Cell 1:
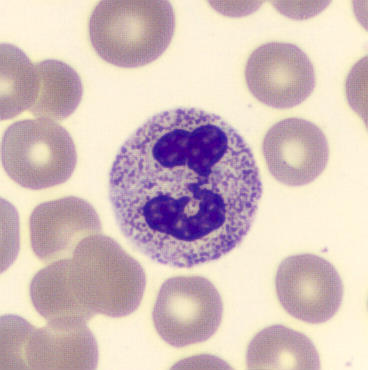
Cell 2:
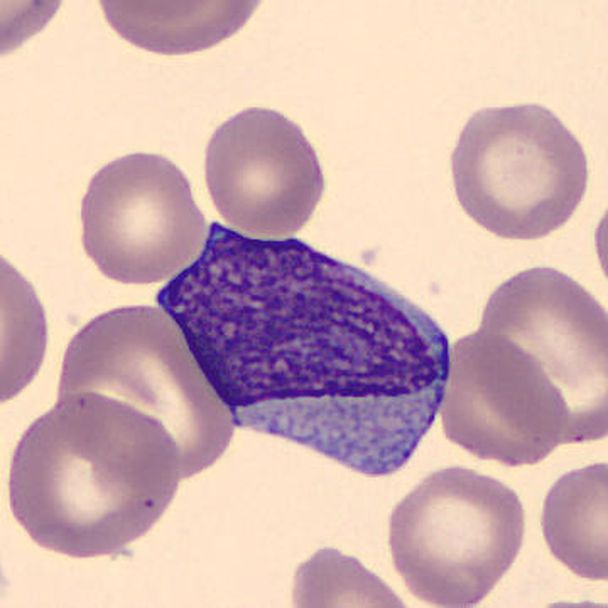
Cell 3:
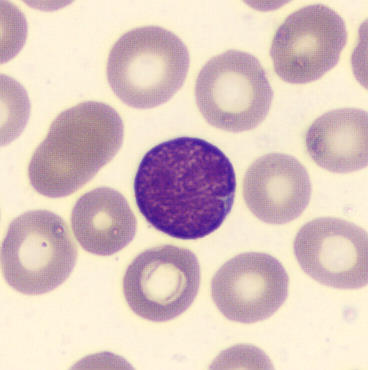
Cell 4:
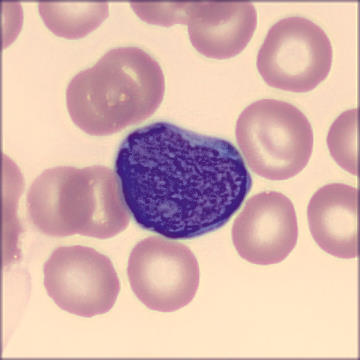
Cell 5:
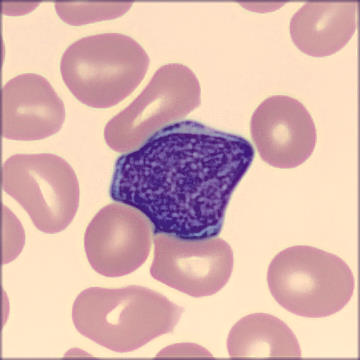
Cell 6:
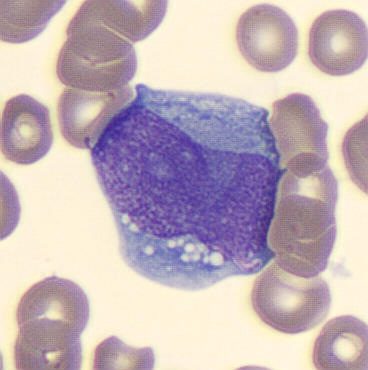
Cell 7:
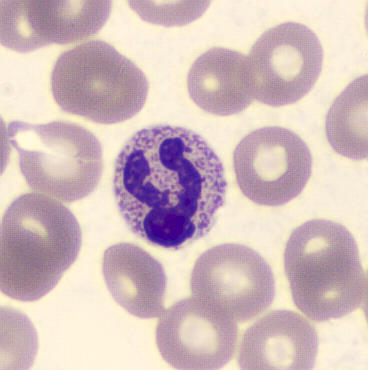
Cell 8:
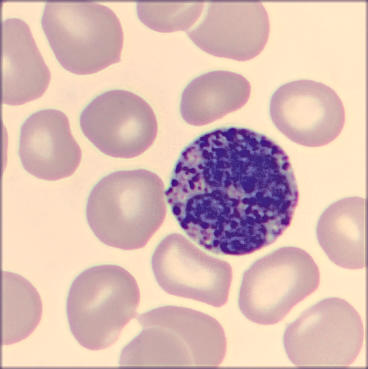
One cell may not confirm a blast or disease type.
Separate pictures from peripheral blood smears.
Cell 1: neutrophil
Cell 2: myeloblast
Cell 3: mantle cell lymphoma cell
Cell 4: undifferentiated blast
Cell 5: undifferentiated blast
Cell 6: monoblast
Cell 7: neutrophil
Cell 8: basophil